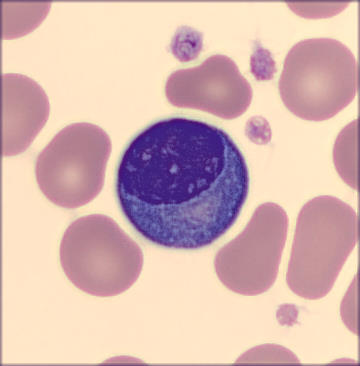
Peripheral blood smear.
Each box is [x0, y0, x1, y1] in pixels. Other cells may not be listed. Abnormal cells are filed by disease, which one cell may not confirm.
Hyperbasophilic/activated lymphocyte: [113, 115, 251, 252]